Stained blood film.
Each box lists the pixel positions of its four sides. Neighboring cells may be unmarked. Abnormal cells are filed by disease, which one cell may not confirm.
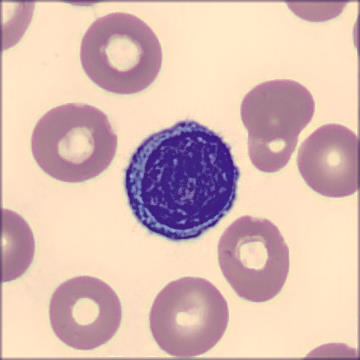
Mantle cell lymphoma cell: left=123, top=118, right=241, bottom=242